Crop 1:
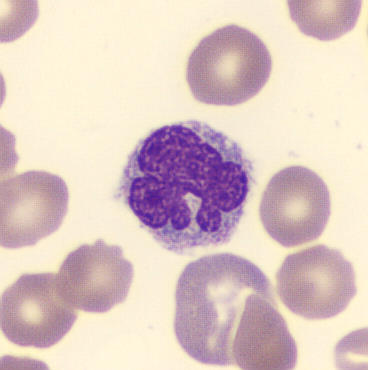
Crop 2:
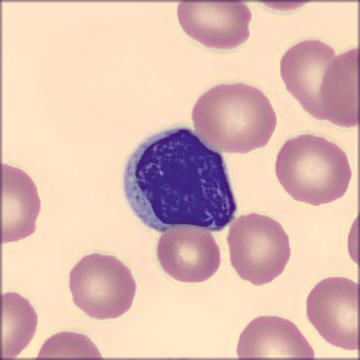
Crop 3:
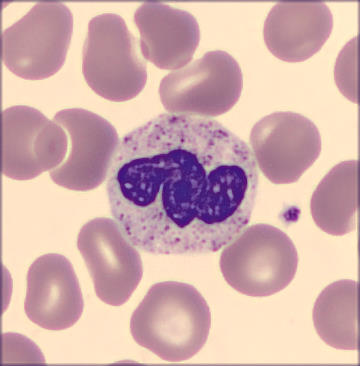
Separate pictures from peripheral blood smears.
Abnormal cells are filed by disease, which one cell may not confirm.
Crop 1: monocyte
Crop 2: chronic lymphocytic leukemia cell
Crop 3: neutrophil